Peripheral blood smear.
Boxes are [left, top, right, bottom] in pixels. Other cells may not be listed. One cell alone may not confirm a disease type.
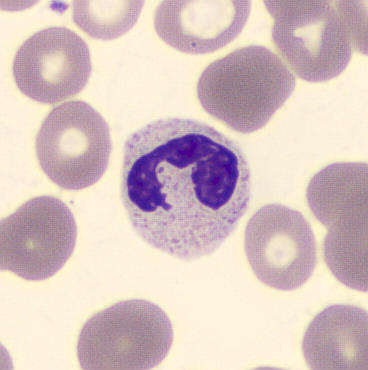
[120, 115, 253, 262]: neutrophil